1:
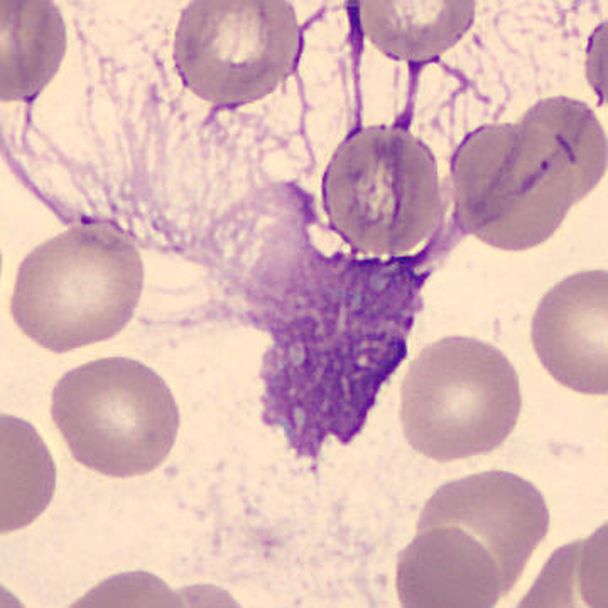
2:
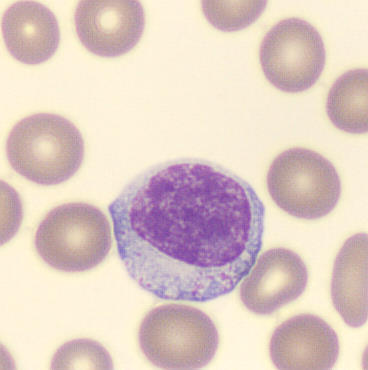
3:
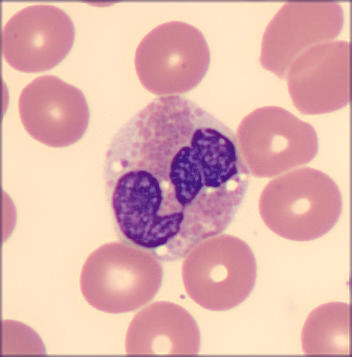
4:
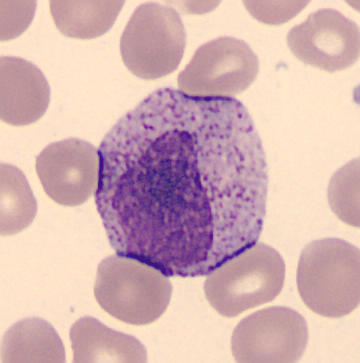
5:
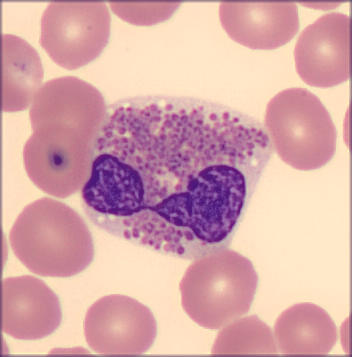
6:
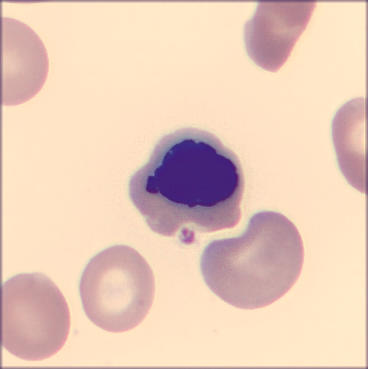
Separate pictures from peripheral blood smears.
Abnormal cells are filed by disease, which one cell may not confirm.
1: lysed cell
2: large granular lymphocyte
3: eosinophil
4: promyelocyte
5: eosinophil
6: erythroblast